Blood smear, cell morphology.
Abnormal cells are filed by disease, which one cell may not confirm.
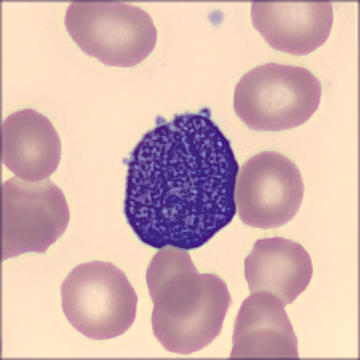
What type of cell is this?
This is an undifferentiated blast.